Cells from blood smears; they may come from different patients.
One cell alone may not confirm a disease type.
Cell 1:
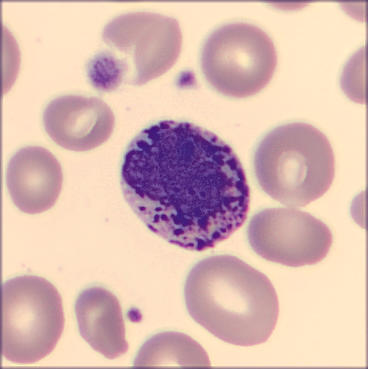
Basophil.
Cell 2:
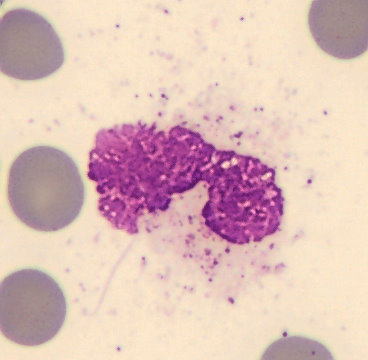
Lysed cell.
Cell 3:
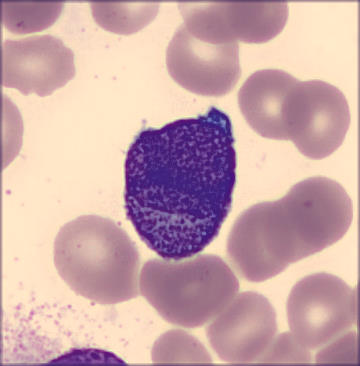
Acute promyelocytic leukemia (AML-M3) cell.
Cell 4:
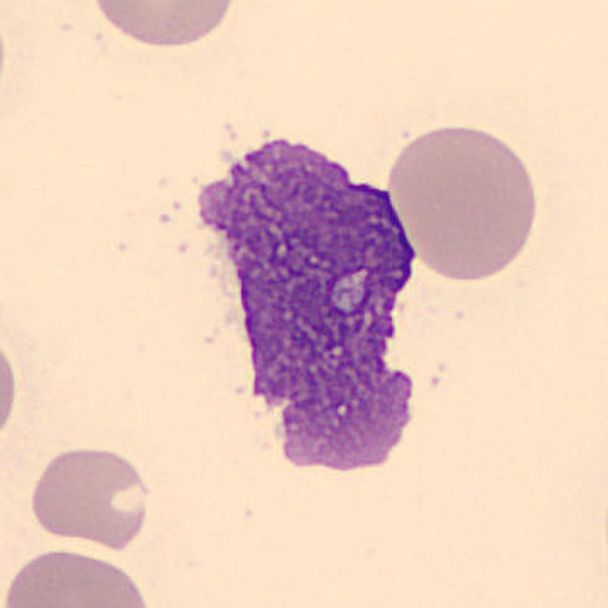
Lysed cell.
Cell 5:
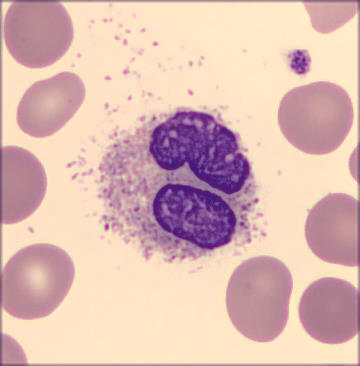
Lysed cell.
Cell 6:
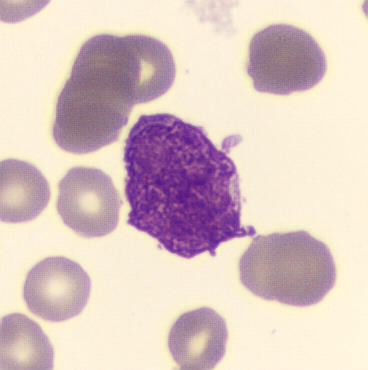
Acute promyelocytic leukemia (AML-M3) cell.